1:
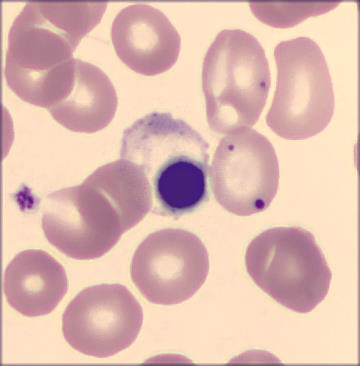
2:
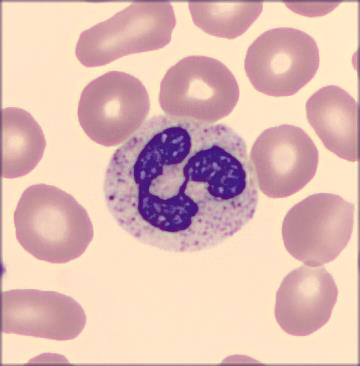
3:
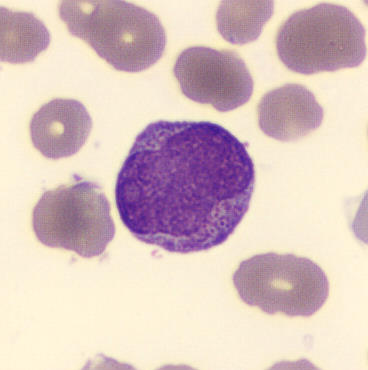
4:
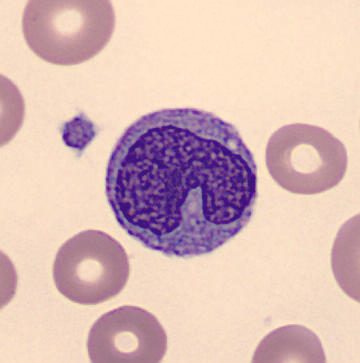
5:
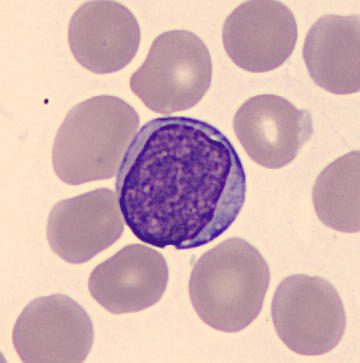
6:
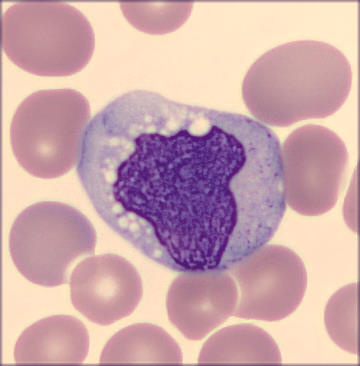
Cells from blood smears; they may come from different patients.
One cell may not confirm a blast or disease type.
1: erythroblast
2: neutrophil
3: acute promyelocytic leukemia (AML-M3) cell
4: monoblast
5: chronic lymphocytic leukemia cell
6: monocyte